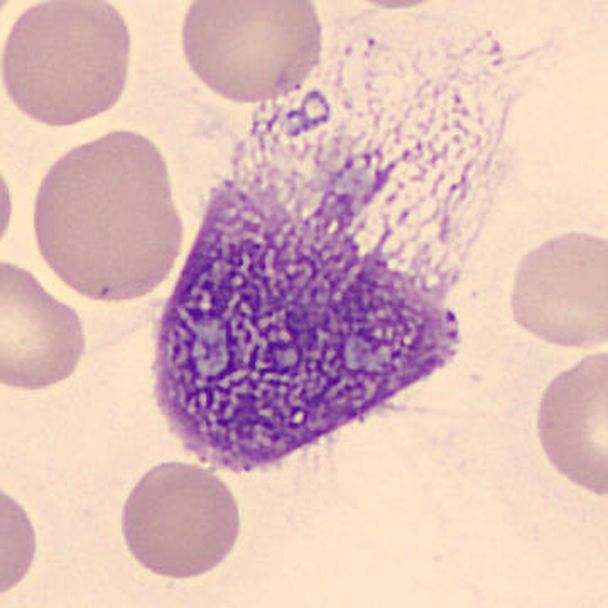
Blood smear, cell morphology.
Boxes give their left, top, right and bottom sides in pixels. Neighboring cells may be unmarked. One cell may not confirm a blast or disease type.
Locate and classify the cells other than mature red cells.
Lysed cell: left=151, top=47, right=502, bottom=473